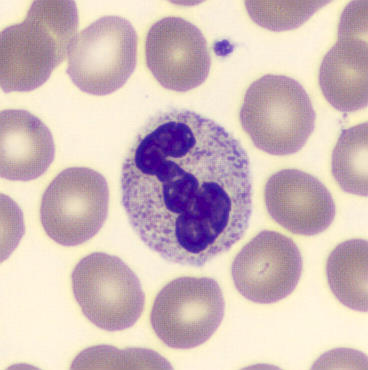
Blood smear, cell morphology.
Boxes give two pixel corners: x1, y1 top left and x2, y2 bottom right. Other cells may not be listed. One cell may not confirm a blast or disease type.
x1=118 y1=107 x2=257 y2=268: neutrophil